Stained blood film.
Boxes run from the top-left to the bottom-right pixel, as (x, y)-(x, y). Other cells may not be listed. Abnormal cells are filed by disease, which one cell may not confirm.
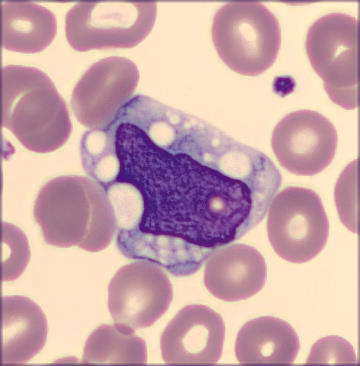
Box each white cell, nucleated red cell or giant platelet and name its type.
Monocyte: (77, 94)-(283, 277)